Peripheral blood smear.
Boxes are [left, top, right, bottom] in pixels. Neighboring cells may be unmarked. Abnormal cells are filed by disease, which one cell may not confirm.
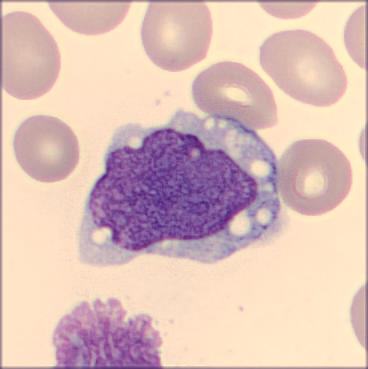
[40, 281, 147, 369]: lysed cell
[76, 107, 285, 267]: monoblast